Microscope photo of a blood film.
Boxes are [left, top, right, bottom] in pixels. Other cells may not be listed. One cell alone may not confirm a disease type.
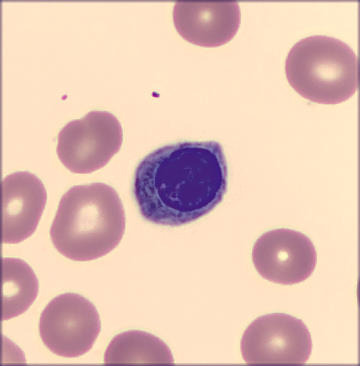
Erythroblast: [131, 137, 228, 227]